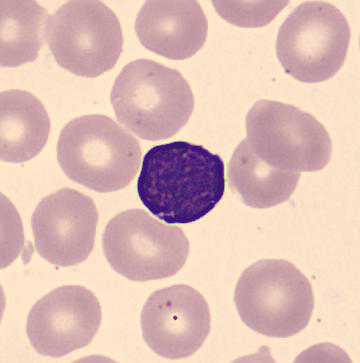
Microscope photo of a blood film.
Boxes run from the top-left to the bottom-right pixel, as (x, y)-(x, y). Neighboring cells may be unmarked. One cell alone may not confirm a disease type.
Follicular lymphoma cell: (135, 138)-(227, 224)